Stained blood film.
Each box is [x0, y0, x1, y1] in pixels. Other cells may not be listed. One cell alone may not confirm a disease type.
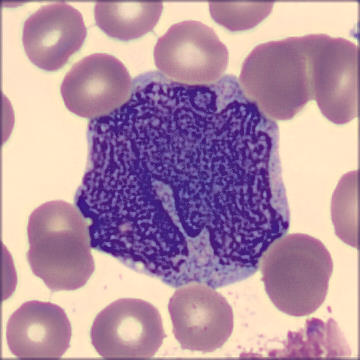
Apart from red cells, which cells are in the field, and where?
Acute promyelocytic leukemia (AML-M3) cell: [77, 66, 286, 289]